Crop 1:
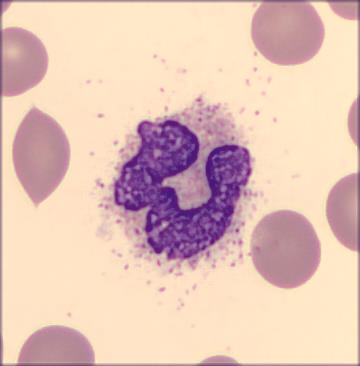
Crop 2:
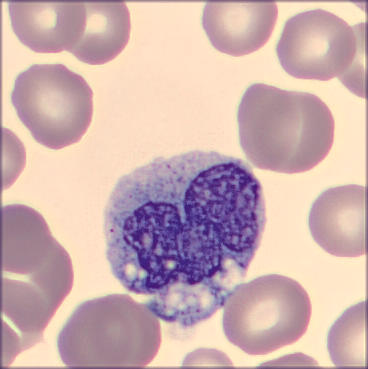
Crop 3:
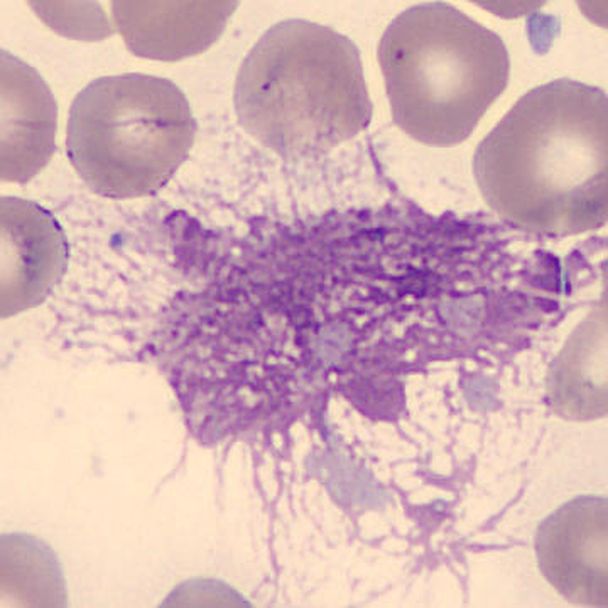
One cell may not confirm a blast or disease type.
Separate pictures from peripheral blood smears.
Crop 1: lysed cell
Crop 2: monocyte
Crop 3: lysed cell